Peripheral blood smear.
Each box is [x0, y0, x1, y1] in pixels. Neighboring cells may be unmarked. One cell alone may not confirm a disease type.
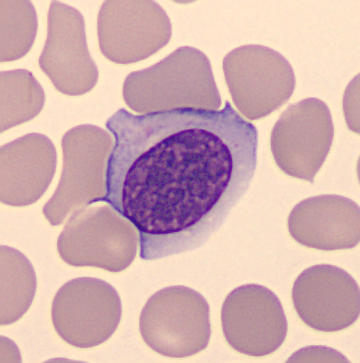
[105, 104, 257, 260]: hyperbasophilic/activated lymphocyte